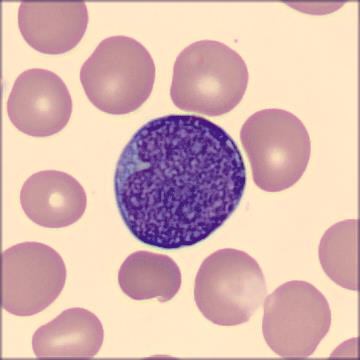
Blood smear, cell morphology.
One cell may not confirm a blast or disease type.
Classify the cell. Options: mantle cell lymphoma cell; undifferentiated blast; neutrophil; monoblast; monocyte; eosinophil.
Undifferentiated blast.